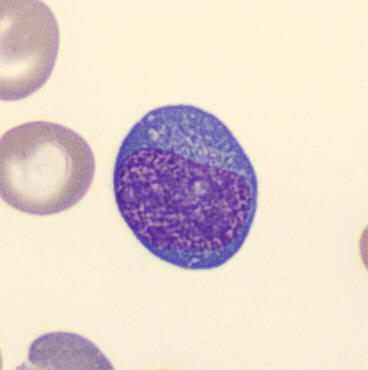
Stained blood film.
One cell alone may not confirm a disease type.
Classified as a hyperbasophilic/activated lymphocyte.